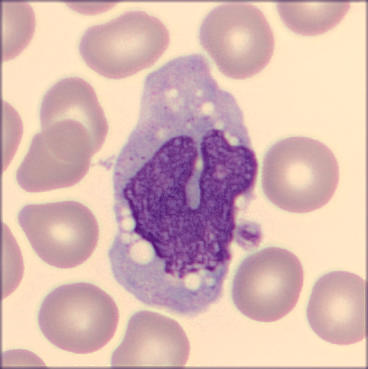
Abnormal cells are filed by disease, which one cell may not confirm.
Peripheral blood smear.
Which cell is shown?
This is a monocyte.